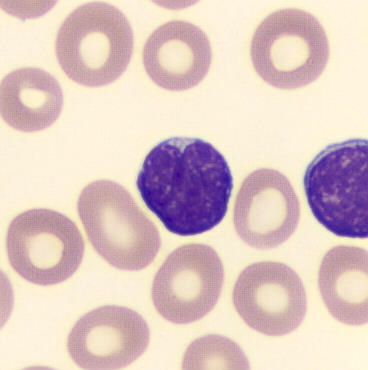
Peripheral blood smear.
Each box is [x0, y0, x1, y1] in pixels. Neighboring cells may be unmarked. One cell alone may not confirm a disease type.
Follicular lymphoma cell: [135, 132, 234, 234]
Mantle cell lymphoma cell: [280, 130, 368, 222]